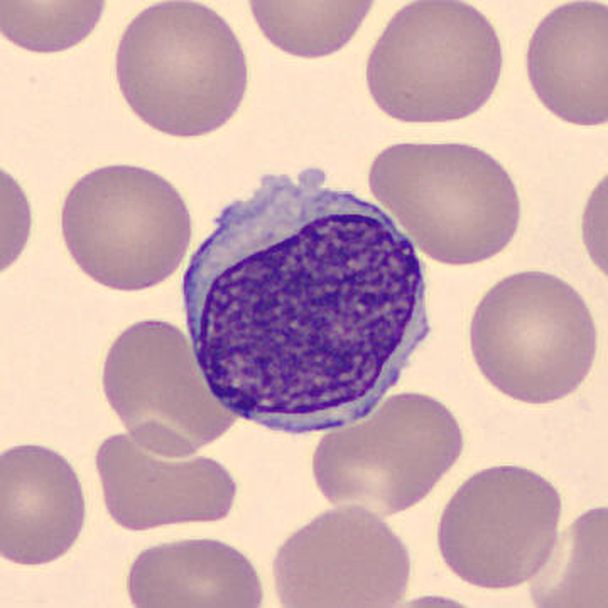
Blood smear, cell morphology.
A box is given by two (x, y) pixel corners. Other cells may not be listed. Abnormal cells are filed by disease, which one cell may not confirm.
Marginal zone lymphoma cell: (183, 167)-(431, 436)